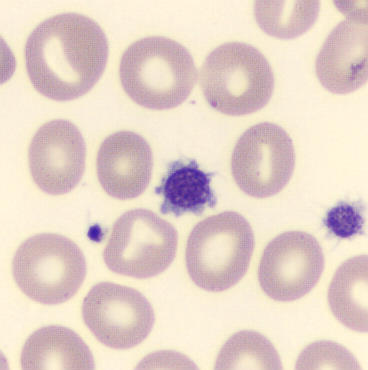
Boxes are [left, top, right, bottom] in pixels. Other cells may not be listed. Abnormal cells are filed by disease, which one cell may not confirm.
Microscope photo of a blood film.
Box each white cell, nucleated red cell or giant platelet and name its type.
Giant platelet: [156, 160, 217, 217]